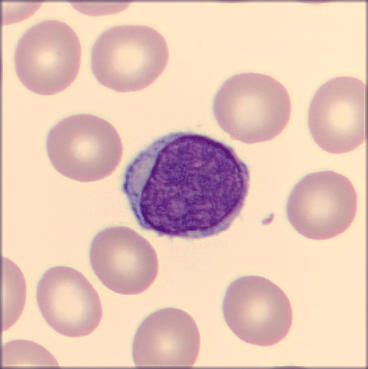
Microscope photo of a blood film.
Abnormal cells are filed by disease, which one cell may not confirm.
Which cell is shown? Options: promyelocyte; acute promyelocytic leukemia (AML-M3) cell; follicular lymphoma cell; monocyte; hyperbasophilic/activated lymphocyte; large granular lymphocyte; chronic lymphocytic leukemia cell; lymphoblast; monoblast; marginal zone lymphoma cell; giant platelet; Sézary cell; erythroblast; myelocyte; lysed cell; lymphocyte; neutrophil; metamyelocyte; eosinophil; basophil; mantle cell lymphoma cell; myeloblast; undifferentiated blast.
Marginal zone lymphoma cell.